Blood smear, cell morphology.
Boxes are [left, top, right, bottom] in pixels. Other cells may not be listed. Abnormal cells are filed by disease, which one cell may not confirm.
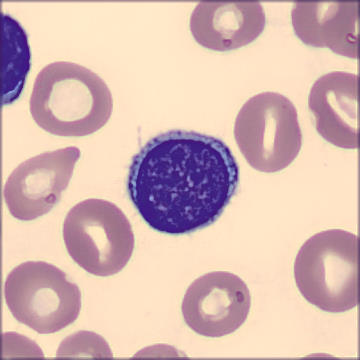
[125, 126, 240, 235]: mantle cell lymphoma cell